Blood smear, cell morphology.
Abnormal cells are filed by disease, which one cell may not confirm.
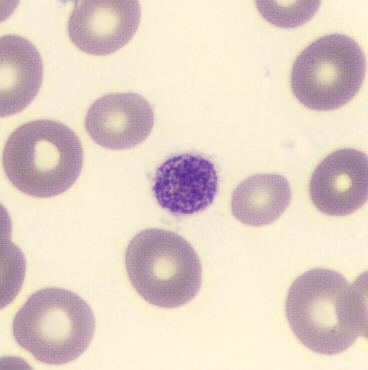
The cell is a giant platelet.